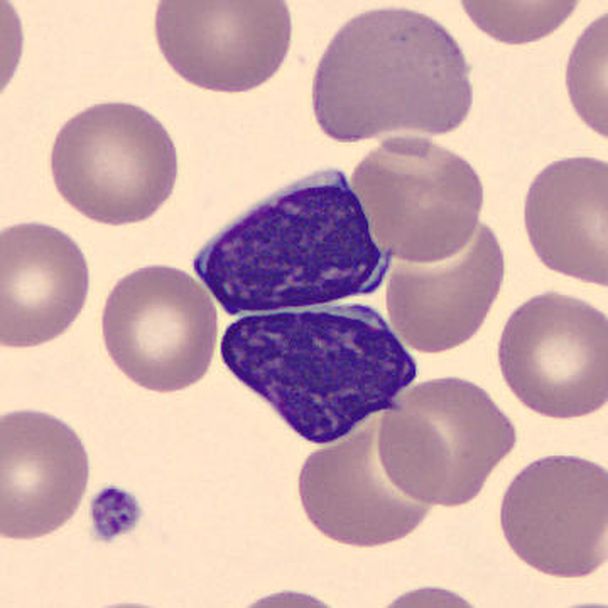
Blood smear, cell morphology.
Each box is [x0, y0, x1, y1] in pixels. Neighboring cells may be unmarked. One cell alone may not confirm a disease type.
Chronic lymphocytic leukemia cell: [191, 168, 385, 312]
Chronic lymphocytic leukemia cell: [204, 259, 414, 447]